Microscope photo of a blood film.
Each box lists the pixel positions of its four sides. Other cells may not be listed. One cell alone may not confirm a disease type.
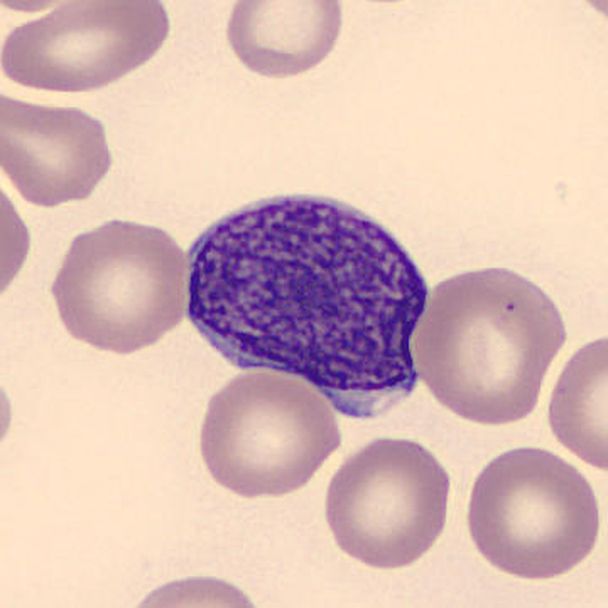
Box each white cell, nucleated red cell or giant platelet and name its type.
Myeloblast: left=182, top=191, right=429, bottom=424